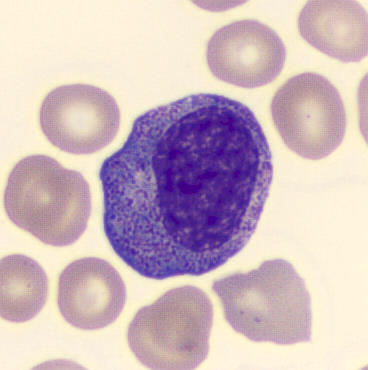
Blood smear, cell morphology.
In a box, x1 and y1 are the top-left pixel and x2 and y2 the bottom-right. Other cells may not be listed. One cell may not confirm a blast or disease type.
Promyelocyte: x1=99 y1=89 x2=273 y2=283